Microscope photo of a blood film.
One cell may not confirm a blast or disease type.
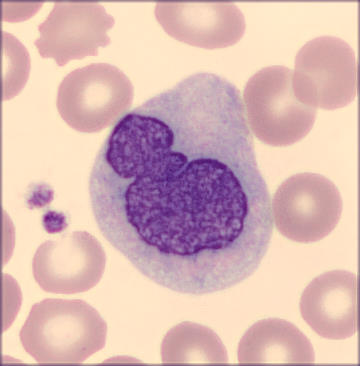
This is a monocyte.